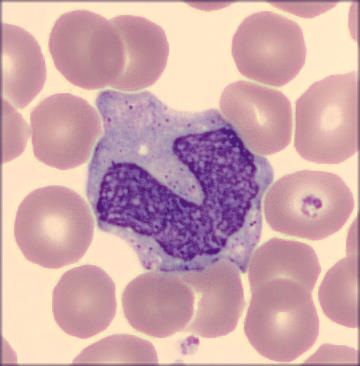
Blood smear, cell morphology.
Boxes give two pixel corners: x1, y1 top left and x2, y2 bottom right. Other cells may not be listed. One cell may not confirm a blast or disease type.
Monocyte: x1=84 y1=95 x2=268 y2=281